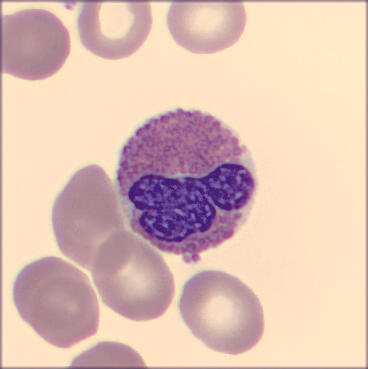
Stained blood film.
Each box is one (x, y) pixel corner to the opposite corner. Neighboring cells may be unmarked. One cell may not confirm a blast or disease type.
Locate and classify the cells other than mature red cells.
Eosinophil: (114, 105) to (257, 261)